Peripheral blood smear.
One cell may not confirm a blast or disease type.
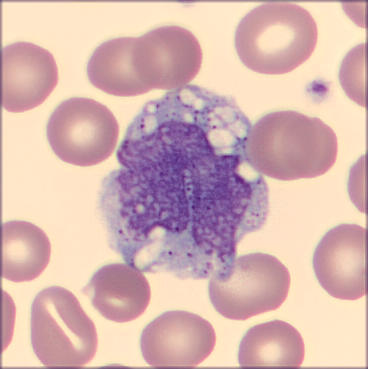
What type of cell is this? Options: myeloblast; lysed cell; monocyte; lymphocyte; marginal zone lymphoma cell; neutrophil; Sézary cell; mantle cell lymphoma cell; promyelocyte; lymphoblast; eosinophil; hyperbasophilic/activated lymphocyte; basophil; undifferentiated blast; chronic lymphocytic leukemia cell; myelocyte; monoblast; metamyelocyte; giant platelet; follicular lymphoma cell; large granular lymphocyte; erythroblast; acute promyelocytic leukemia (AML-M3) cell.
Monocyte.